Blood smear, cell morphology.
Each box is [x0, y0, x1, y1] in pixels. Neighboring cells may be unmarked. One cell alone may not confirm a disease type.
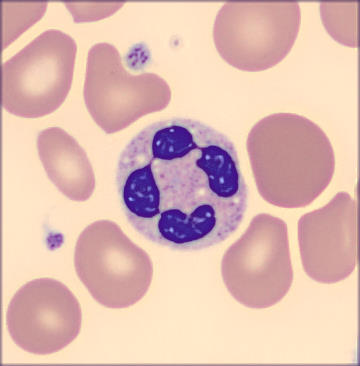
[115, 116, 250, 254]: neutrophil